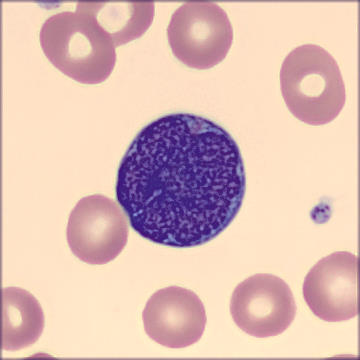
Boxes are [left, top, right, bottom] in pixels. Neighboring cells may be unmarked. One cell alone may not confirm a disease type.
Microscope photo of a blood film.
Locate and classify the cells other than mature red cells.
Acute promyelocytic leukemia (AML-M3) cell: [114, 110, 249, 250]